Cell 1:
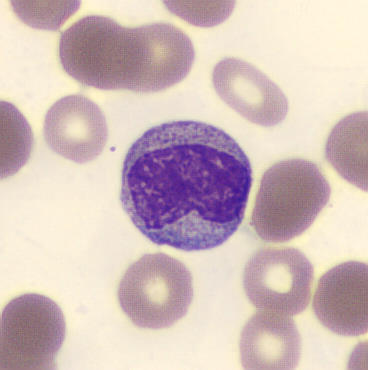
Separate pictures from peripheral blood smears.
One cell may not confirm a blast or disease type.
Metamyelocyte.
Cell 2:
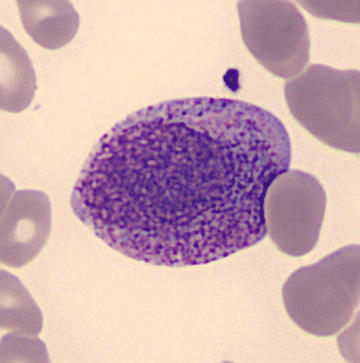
Promyelocyte.
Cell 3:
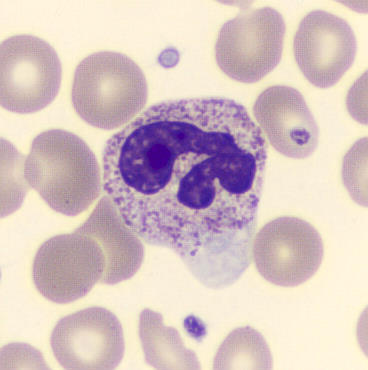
Neutrophil.